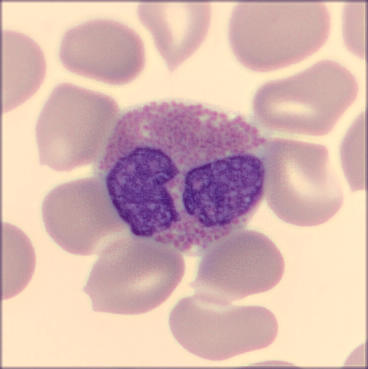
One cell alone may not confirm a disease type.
Microscope photo of a blood film.
Eosinophil.